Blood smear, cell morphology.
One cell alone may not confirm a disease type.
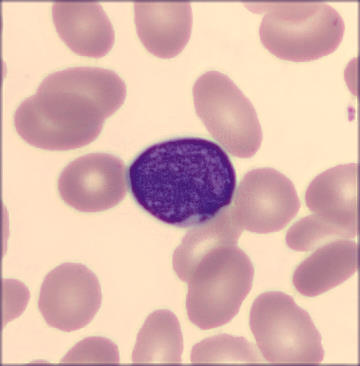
Classified as a lymphoblast.